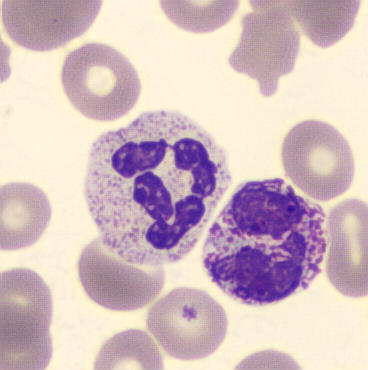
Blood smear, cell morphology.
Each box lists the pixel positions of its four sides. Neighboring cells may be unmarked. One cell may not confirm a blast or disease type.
left=81, top=108, right=232, bottom=268: neutrophil